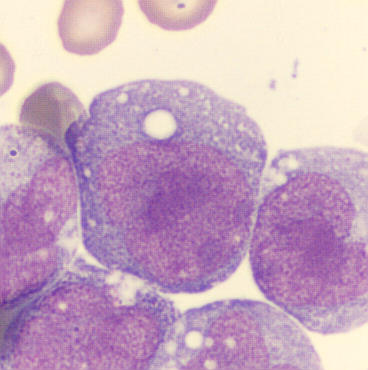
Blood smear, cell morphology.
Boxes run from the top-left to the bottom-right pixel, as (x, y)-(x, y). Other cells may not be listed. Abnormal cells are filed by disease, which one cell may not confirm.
(72, 76)-(268, 295): monoblast
(245, 144)-(368, 337): monoblast